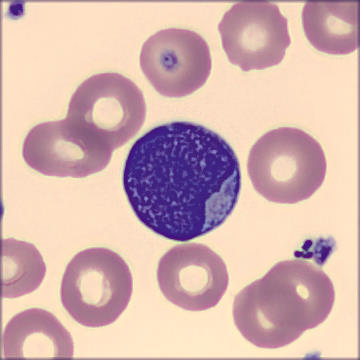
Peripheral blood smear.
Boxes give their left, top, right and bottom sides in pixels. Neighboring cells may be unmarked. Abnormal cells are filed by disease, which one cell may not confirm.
Undifferentiated blast: left=121, top=118, right=243, bottom=242